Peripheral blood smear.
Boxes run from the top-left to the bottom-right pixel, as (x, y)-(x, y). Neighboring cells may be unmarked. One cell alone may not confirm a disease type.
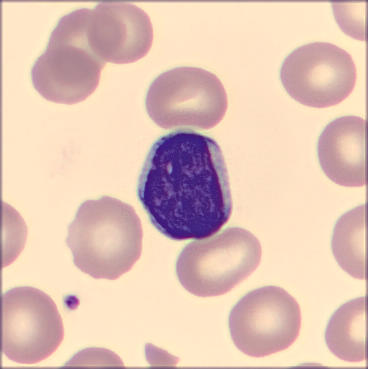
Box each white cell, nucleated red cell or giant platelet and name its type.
Chronic lymphocytic leukemia cell: (135, 130)-(232, 242)